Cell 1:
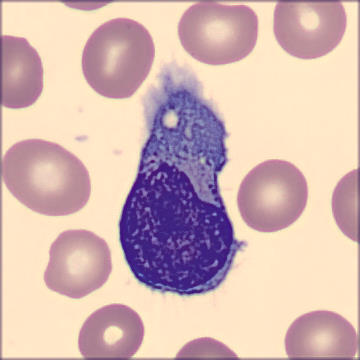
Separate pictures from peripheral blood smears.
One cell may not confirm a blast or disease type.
Acute promyelocytic leukemia (AML-M3) cell.
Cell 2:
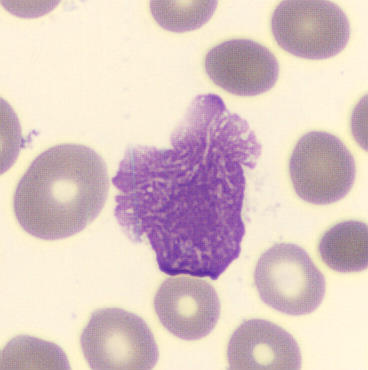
Lysed cell.
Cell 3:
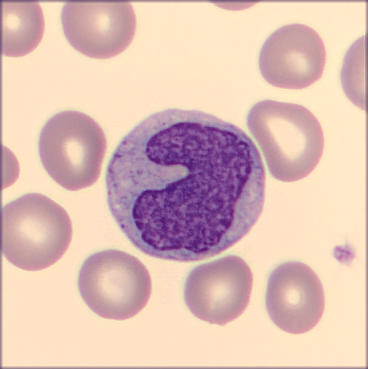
Monocyte.